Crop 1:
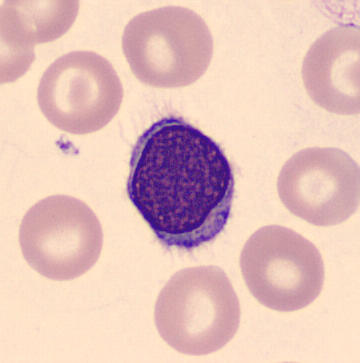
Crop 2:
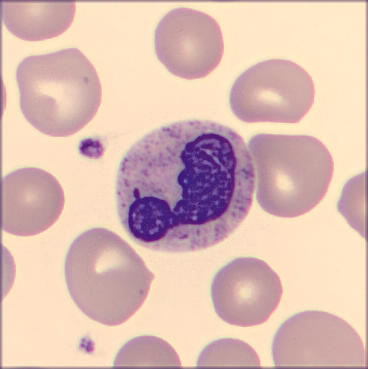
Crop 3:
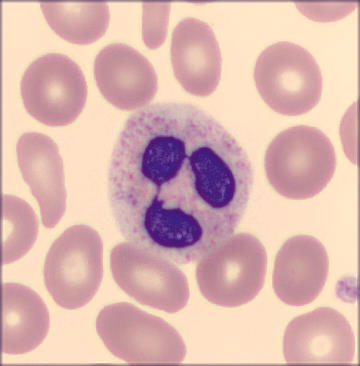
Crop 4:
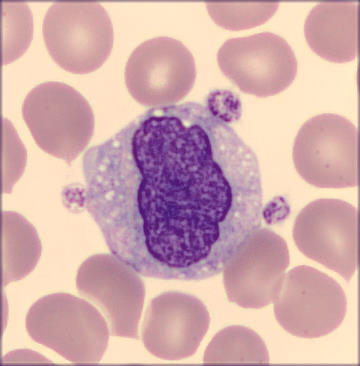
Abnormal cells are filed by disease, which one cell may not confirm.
Stained blood films; one typed cell per picture, not always from one patient.
Crop 1: marginal zone lymphoma cell
Crop 2: neutrophil
Crop 3: neutrophil
Crop 4: monocyte